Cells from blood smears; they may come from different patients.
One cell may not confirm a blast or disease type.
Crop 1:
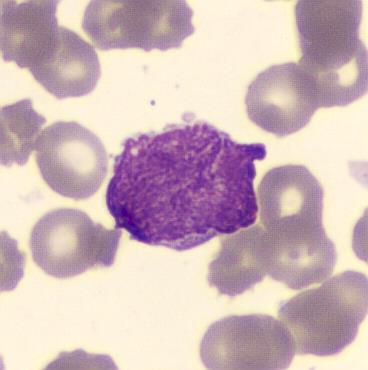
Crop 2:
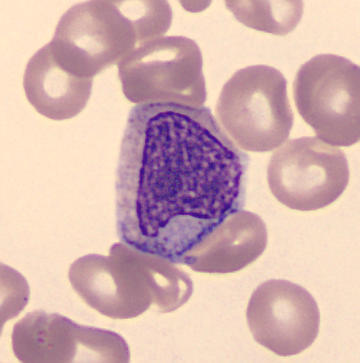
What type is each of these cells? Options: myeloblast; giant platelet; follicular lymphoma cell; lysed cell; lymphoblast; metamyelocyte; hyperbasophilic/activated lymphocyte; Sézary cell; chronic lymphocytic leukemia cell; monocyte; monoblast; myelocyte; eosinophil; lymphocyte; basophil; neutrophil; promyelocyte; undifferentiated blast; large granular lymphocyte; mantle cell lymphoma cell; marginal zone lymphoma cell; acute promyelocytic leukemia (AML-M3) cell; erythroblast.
Crop 1: acute promyelocytic leukemia (AML-M3) cell
Crop 2: myelocyte